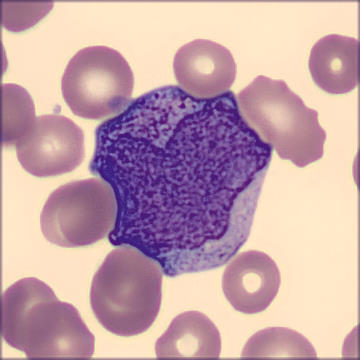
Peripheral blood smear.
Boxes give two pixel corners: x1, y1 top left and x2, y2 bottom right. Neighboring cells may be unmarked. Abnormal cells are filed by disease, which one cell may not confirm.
Acute promyelocytic leukemia (AML-M3) cell: x1=89 y1=80 x2=273 y2=277